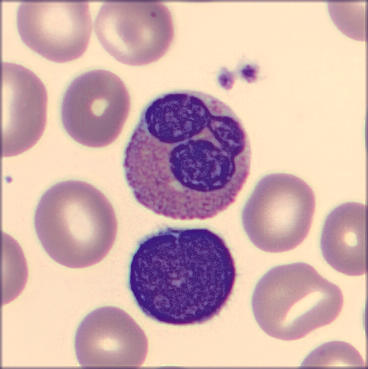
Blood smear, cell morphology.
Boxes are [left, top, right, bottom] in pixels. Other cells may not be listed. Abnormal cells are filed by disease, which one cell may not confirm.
Eosinophil: [122, 87, 252, 224]
Lymphocyte: [126, 222, 238, 325]